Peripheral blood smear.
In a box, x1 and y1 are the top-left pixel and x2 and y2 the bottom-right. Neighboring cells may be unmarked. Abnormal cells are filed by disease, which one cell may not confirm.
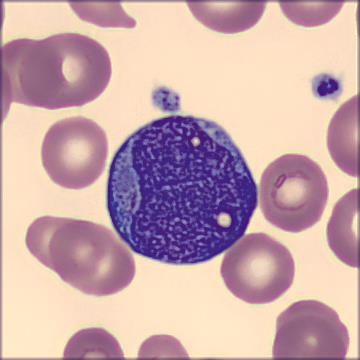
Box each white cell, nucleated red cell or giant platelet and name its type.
Myeloblast: x1=103 y1=113 x2=257 y2=267